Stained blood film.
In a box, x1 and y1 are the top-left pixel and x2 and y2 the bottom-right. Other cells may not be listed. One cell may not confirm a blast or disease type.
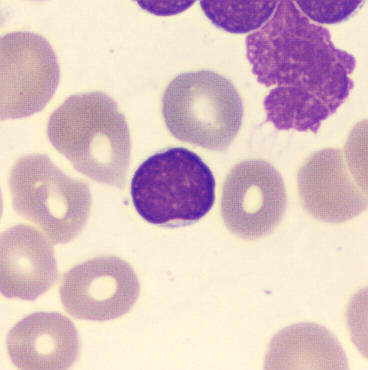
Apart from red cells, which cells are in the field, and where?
Follicular lymphoma cell: x1=129 y1=145 x2=216 y2=229
Lysed cell: x1=236 y1=17 x2=343 y2=121